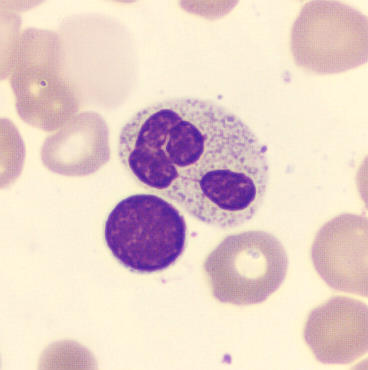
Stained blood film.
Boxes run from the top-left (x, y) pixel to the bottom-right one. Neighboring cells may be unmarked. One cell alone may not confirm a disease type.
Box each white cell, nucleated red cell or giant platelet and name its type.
Neutrophil: (85, 89) to (288, 217)
Follicular lymphoma cell: (86, 194) to (240, 332)